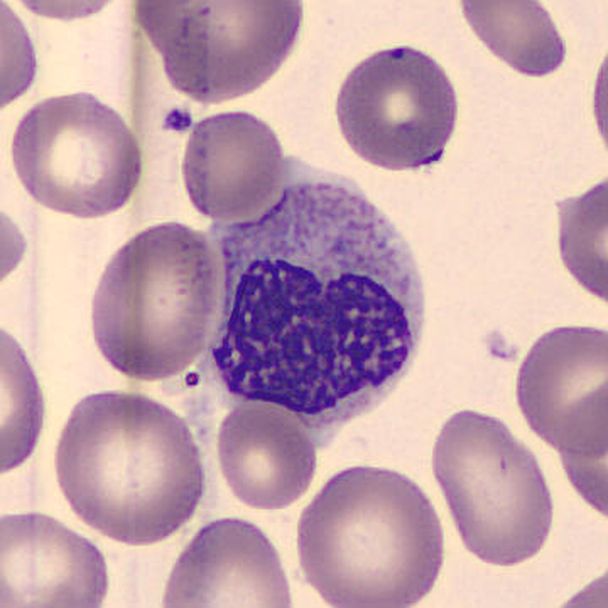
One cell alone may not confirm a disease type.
Microscope photo of a blood film.
The cell is a metamyelocyte.